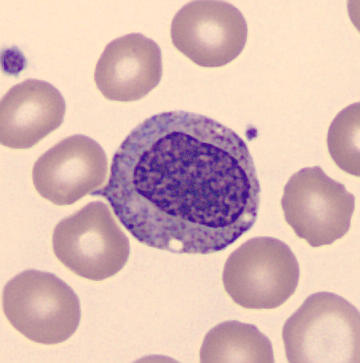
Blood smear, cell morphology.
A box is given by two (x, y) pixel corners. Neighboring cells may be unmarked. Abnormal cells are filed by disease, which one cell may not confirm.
Myelocyte: (106, 106)-(261, 255)